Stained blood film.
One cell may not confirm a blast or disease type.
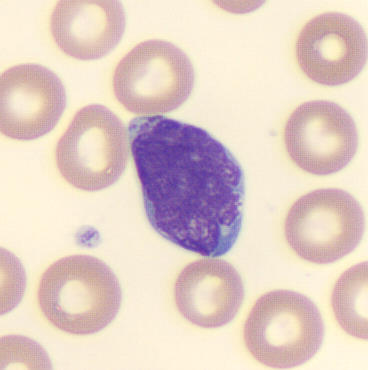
The cell is a lymphoblast.